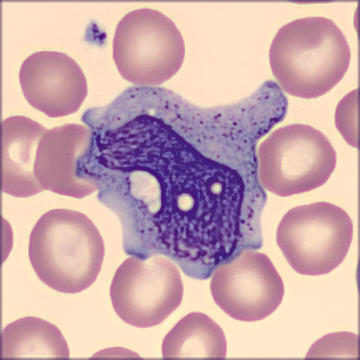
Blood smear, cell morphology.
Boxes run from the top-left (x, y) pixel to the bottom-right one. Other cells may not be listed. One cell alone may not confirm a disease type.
(80, 84) to (277, 280): monocyte